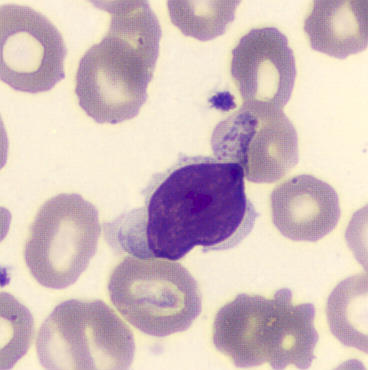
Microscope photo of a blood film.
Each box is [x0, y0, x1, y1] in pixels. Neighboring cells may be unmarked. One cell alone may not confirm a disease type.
[119, 152, 258, 262]: lymphocyte